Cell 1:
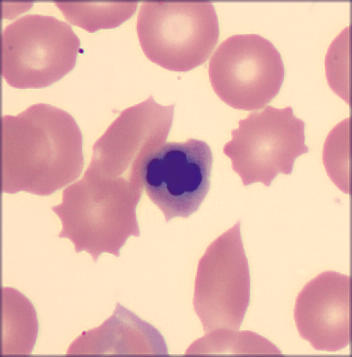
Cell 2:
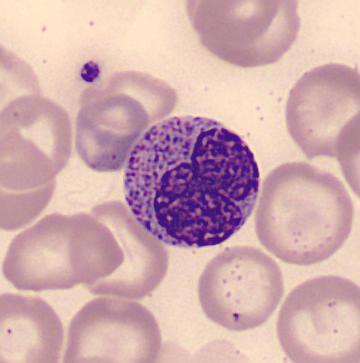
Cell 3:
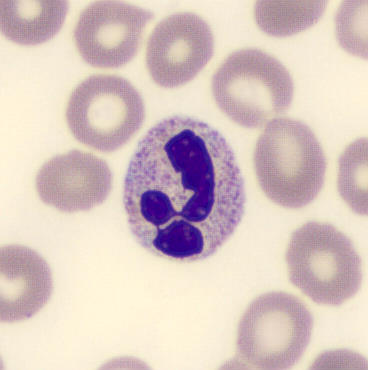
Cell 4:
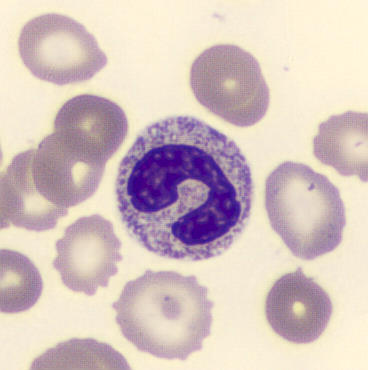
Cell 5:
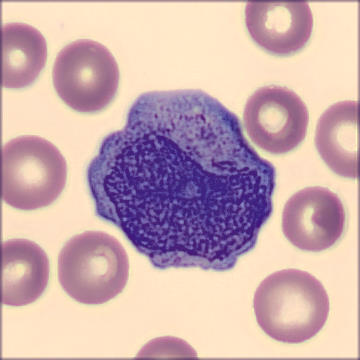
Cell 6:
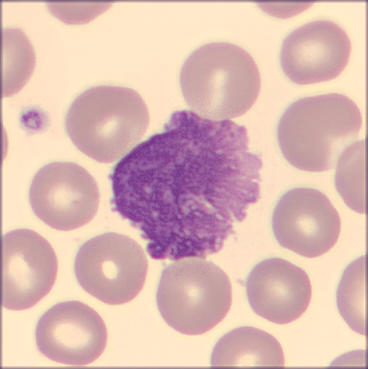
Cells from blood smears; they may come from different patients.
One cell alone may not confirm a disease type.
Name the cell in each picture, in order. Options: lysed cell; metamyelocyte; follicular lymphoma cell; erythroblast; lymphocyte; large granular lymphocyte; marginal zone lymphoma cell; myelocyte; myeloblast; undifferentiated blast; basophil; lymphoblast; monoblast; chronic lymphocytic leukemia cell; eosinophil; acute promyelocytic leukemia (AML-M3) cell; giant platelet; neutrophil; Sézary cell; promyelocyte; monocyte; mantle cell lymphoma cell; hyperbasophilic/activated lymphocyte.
Cell 1: erythroblast
Cell 2: metamyelocyte
Cell 3: neutrophil
Cell 4: neutrophil
Cell 5: acute promyelocytic leukemia (AML-M3) cell
Cell 6: lysed cell